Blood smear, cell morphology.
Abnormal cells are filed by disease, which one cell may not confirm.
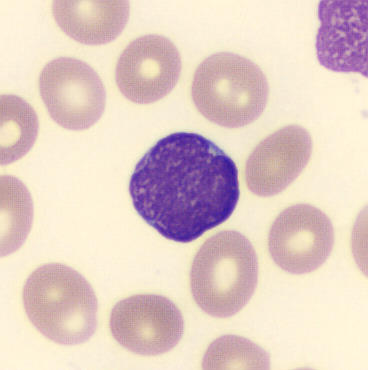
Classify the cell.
This is a mantle cell lymphoma cell.